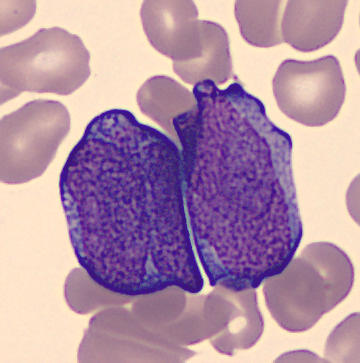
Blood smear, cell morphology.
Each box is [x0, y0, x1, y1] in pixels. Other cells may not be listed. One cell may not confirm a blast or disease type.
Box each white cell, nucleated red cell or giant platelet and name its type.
Myeloblast: [56, 104, 201, 313]
Myeloblast: [173, 76, 303, 293]